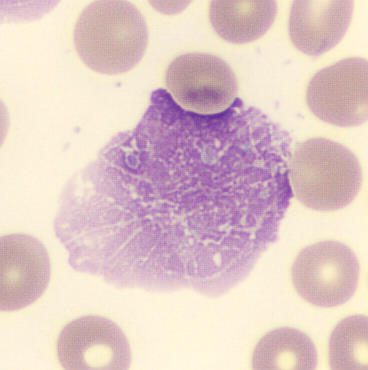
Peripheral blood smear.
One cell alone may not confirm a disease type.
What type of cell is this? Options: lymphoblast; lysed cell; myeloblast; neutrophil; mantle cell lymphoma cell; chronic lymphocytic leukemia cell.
This is a lysed cell.